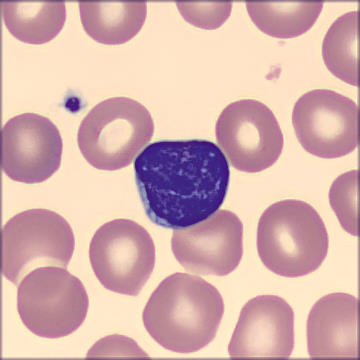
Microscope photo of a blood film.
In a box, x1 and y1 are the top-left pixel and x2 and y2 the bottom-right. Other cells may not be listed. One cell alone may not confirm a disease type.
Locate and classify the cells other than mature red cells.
Chronic lymphocytic leukemia cell: x1=133 y1=136 x2=231 y2=230